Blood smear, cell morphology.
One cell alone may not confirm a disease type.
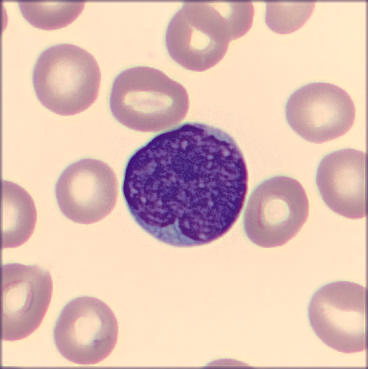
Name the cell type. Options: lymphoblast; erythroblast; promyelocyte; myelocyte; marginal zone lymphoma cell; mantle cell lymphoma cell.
Lymphoblast.